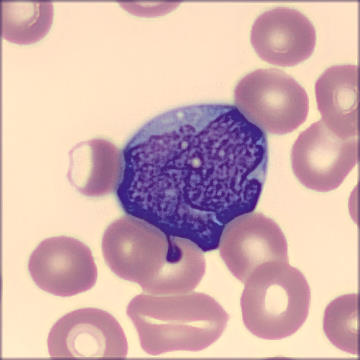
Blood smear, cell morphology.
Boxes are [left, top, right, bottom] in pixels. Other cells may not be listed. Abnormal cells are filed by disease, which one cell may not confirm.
[112, 99, 271, 251]: undifferentiated blast